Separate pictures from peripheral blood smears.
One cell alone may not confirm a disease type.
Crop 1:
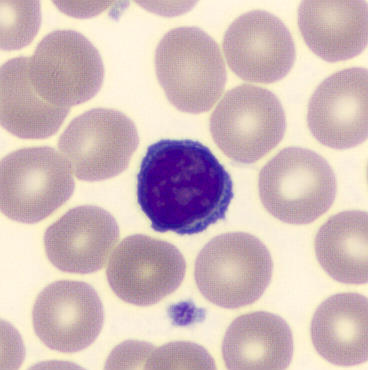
Lymphocyte.
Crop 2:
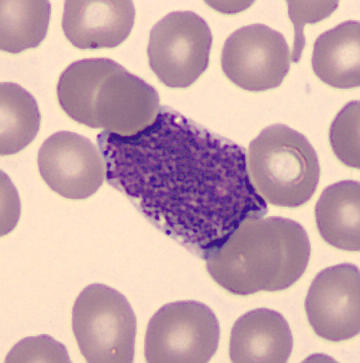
Myelocyte.
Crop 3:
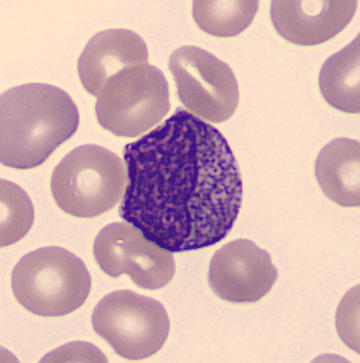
Myelocyte.
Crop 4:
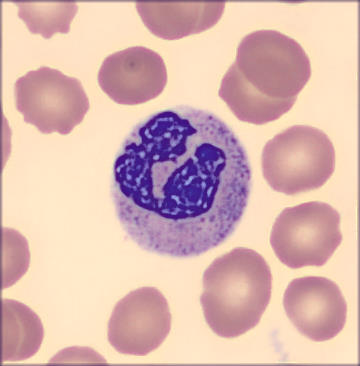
Neutrophil.